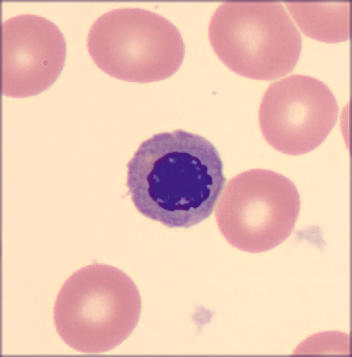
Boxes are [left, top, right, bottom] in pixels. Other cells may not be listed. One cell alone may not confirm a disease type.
Microscope photo of a blood film.
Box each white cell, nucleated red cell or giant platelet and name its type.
Erythroblast: [126, 130, 224, 229]